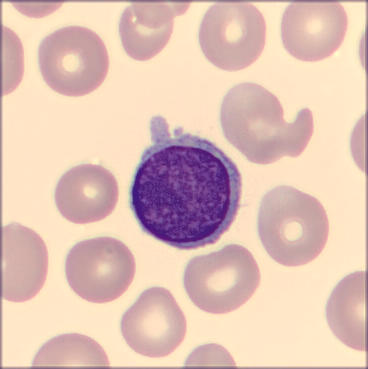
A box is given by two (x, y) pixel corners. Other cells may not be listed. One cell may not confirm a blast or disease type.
Peripheral blood smear.
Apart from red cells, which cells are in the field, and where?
Lymphocyte: (128, 122)-(242, 250)